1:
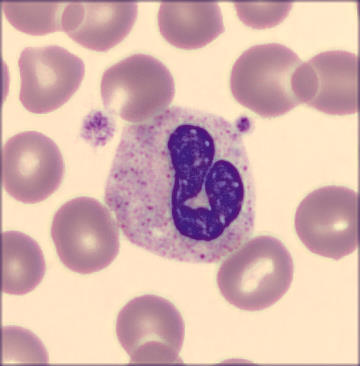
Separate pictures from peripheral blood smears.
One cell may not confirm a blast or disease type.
Neutrophil.
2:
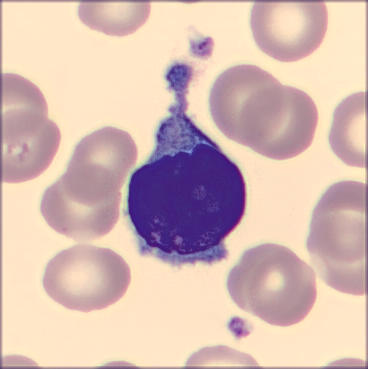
Sézary cell.
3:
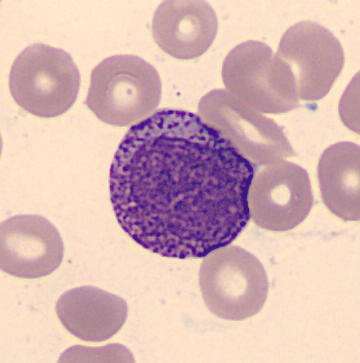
Promyelocyte.